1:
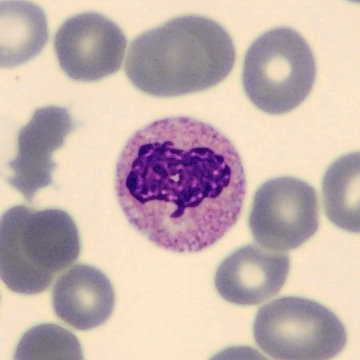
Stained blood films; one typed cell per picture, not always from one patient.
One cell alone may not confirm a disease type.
Neutrophil.
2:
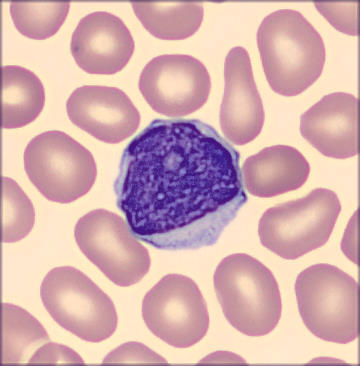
Chronic lymphocytic leukemia cell.